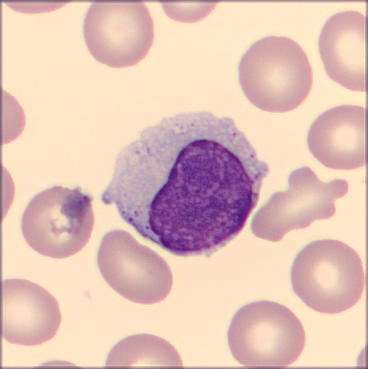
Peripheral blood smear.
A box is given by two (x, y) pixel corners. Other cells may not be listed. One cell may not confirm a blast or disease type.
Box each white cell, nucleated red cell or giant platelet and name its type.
Large granular lymphocyte: (103, 108)-(266, 257)